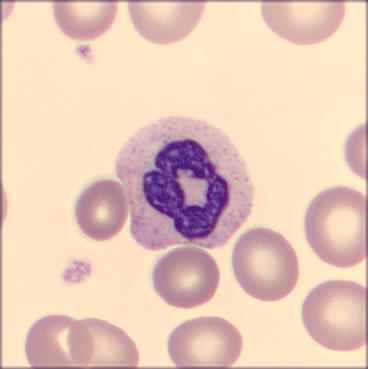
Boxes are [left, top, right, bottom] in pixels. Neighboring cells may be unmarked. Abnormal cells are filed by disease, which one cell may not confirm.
Blood smear, cell morphology.
[115, 115, 254, 251]: neutrophil